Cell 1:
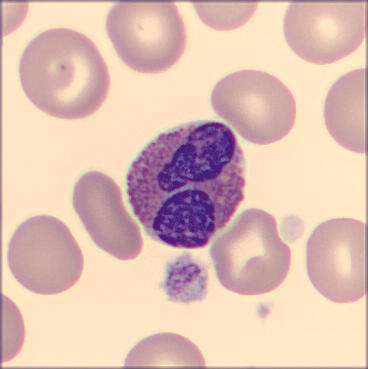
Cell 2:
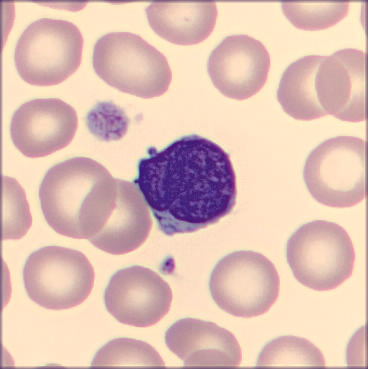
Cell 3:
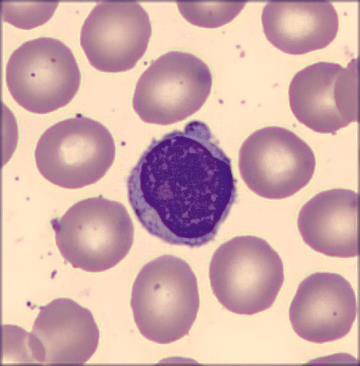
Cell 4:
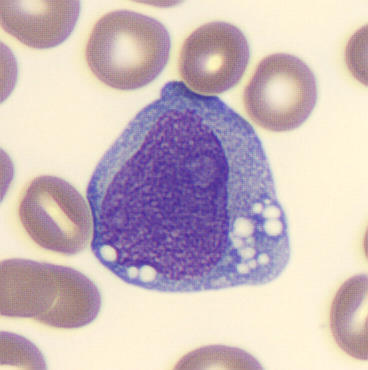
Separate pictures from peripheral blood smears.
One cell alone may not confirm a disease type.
Cell 1: eosinophil
Cell 2: Sézary cell
Cell 3: large granular lymphocyte
Cell 4: monoblast